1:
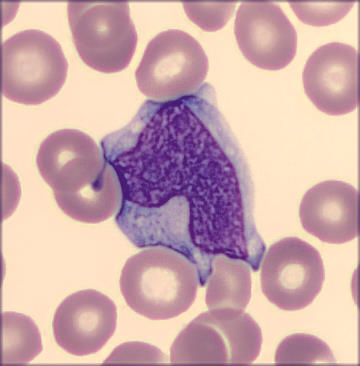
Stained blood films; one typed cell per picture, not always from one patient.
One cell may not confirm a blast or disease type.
Hyperbasophilic/activated lymphocyte.
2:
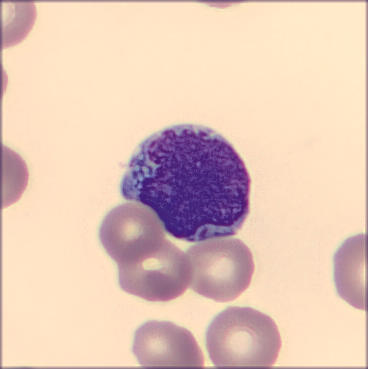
Undifferentiated blast.
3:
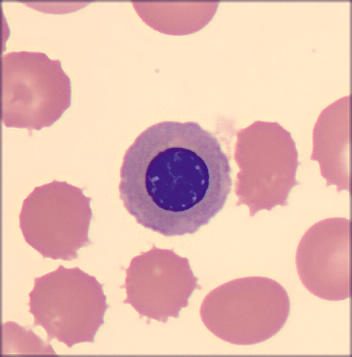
Erythroblast.
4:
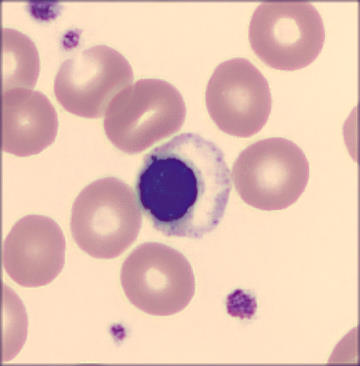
Erythroblast.
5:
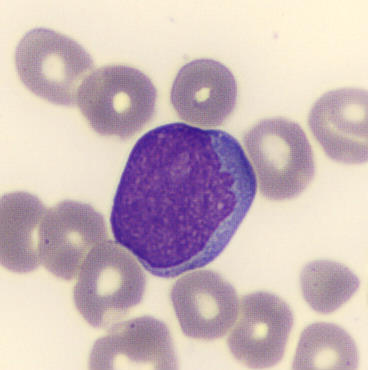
Myeloblast.
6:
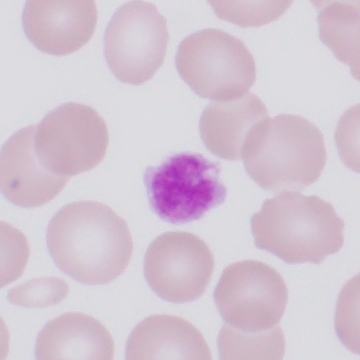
Giant platelet.
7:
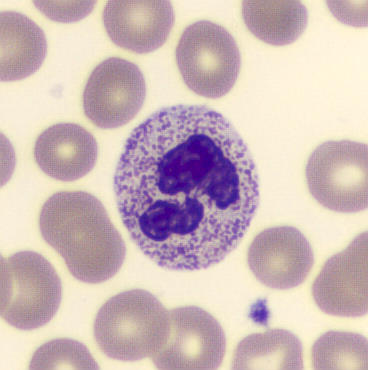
Neutrophil.
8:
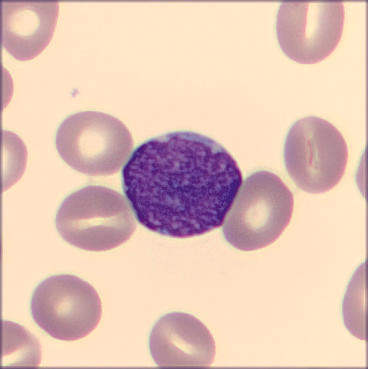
Lymphoblast.